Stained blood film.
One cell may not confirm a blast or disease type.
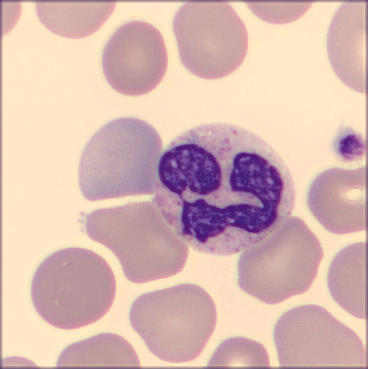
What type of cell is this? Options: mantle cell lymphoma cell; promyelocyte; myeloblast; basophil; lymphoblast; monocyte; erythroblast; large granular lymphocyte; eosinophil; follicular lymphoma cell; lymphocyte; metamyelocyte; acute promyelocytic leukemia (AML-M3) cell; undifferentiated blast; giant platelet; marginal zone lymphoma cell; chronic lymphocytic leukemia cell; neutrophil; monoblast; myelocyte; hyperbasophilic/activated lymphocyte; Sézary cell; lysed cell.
Neutrophil.